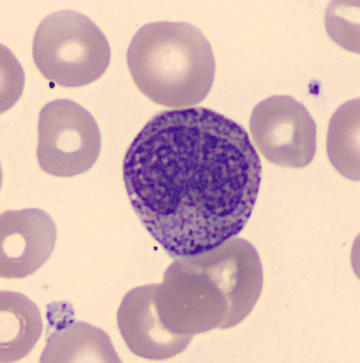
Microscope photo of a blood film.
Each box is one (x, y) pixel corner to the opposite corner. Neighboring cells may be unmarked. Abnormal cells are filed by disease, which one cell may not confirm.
(119, 104) to (263, 257): myelocyte